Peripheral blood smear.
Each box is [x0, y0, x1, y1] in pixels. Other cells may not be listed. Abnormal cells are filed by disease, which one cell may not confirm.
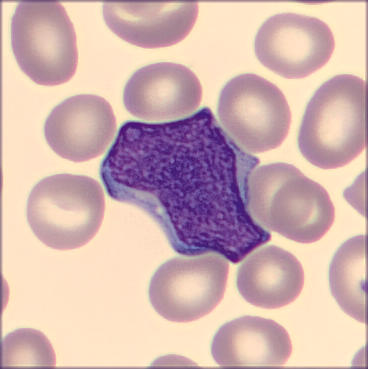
[98, 105, 269, 265]: undifferentiated blast